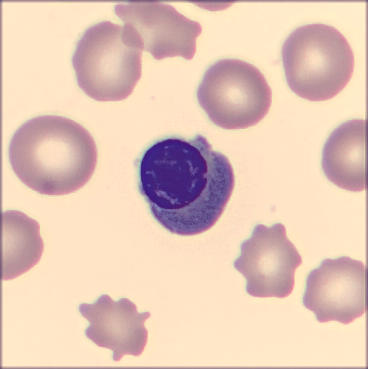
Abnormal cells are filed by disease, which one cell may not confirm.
Peripheral blood smear.
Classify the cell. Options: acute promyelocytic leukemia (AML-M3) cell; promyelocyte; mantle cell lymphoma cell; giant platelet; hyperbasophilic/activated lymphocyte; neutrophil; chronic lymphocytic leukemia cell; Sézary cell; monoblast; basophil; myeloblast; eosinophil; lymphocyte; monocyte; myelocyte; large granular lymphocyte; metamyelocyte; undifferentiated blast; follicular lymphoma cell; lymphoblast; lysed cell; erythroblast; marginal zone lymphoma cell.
The cell is an erythroblast.